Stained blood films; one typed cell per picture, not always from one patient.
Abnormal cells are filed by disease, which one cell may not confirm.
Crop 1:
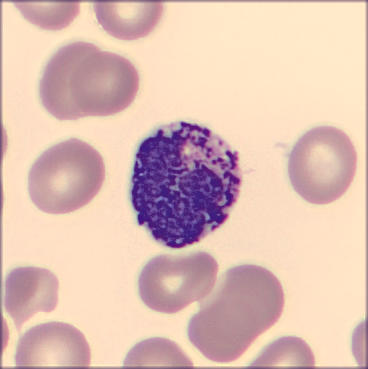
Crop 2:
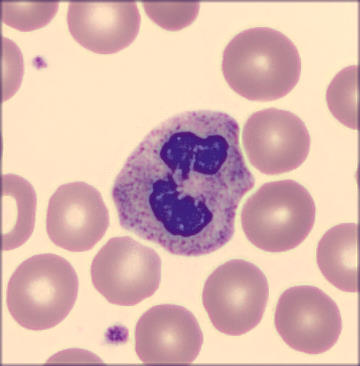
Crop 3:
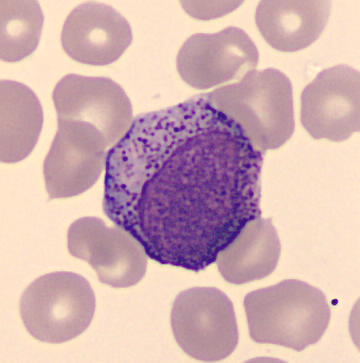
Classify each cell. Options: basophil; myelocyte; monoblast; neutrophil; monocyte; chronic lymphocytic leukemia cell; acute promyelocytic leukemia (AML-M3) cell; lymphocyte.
Crop 1: basophil
Crop 2: neutrophil
Crop 3: myelocyte